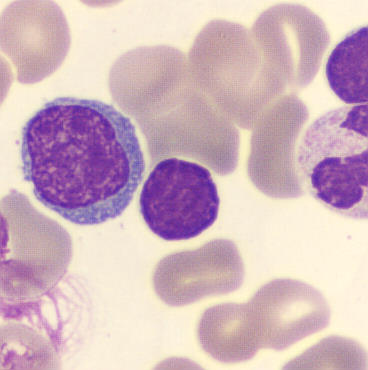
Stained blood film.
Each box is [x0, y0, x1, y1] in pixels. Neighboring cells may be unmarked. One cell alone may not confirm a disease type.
[31, 69, 140, 209]: monocyte
[136, 155, 222, 241]: follicular lymphoma cell